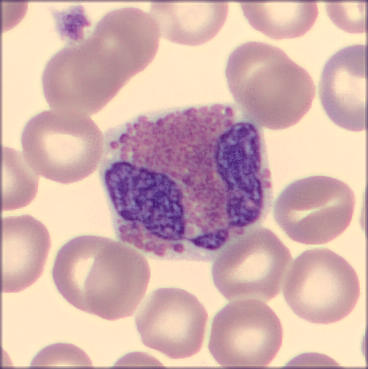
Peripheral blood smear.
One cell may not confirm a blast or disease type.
The cell is an eosinophil.